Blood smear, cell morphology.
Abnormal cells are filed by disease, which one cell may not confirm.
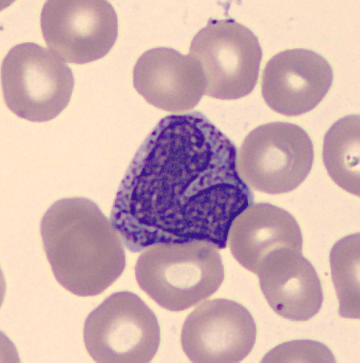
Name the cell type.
The cell is a metamyelocyte.